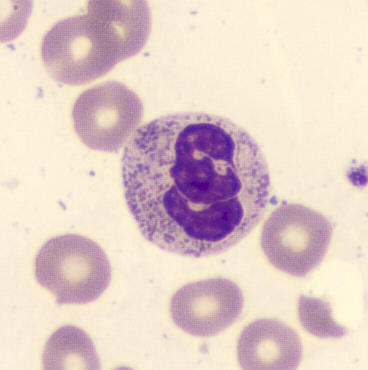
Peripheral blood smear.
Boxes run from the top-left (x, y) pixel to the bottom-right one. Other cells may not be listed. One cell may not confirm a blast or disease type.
Neutrophil: (119, 106) to (272, 260)